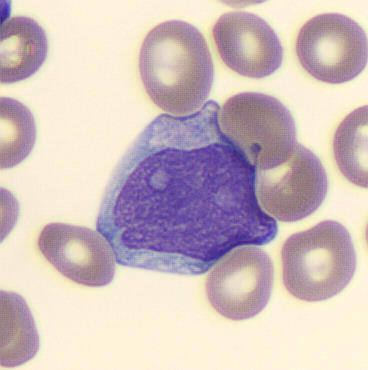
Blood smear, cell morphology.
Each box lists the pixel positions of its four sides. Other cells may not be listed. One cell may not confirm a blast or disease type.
Myeloblast: left=92, top=98, right=279, bottom=278